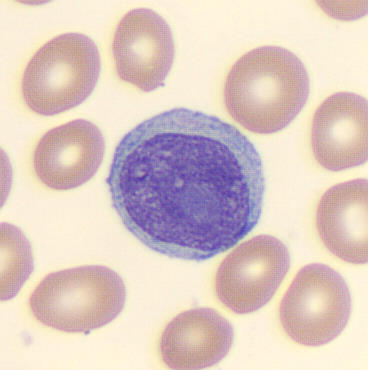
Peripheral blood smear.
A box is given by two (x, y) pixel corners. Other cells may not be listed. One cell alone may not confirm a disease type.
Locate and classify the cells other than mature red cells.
Mantle cell lymphoma cell: (105, 104)-(269, 262)